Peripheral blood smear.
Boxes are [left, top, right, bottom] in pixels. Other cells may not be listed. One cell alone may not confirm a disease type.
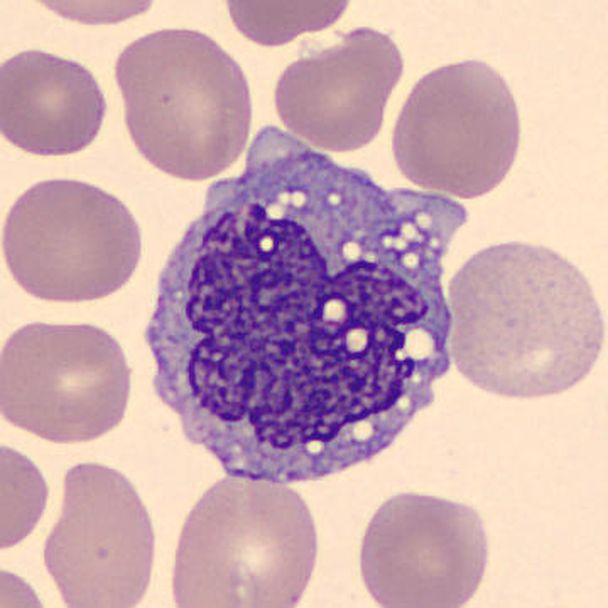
[143, 121, 455, 492]: monoblast